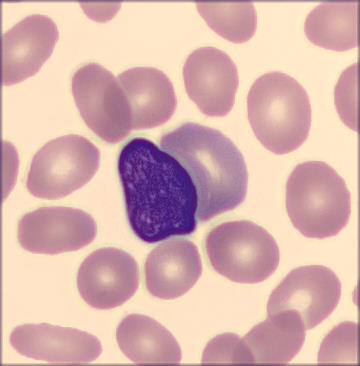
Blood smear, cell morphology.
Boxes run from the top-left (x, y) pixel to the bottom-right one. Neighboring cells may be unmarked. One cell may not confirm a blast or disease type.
Lymphoblast: (113, 133) to (199, 243)